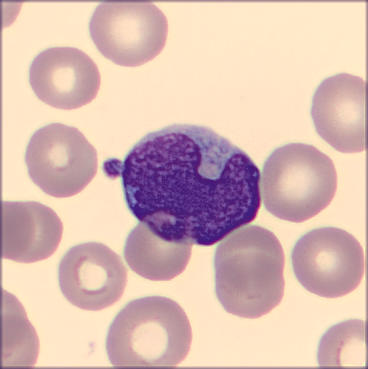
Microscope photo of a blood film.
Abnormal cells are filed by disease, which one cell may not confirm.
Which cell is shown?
Lymphoblast.